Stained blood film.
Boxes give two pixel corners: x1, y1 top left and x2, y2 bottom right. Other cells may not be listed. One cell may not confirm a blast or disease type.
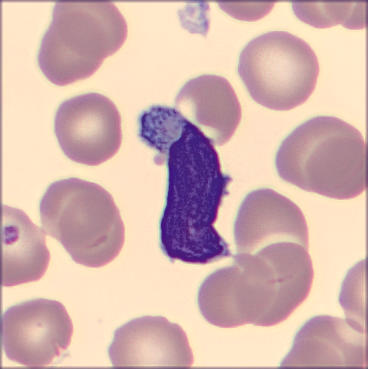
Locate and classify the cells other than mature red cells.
Lymphocyte: x1=147 y1=106 x2=228 y2=266